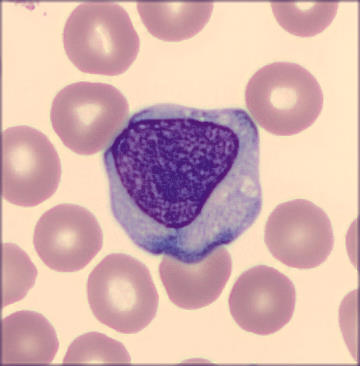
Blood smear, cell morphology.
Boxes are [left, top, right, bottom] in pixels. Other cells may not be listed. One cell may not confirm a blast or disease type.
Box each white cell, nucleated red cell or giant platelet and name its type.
Hyperbasophilic/activated lymphocyte: [102, 100, 261, 261]